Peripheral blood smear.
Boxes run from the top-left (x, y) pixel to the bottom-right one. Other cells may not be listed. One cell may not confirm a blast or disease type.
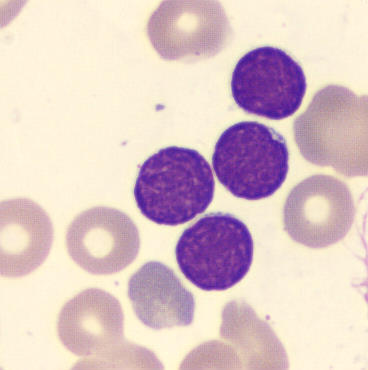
4 cells are marked: follicular lymphoma cell (4).
Follicular lymphoma cell: (131, 142) to (215, 227)
Follicular lymphoma cell: (173, 210) to (256, 292)
Follicular lymphoma cell: (210, 118) to (290, 201)
Follicular lymphoma cell: (228, 45) to (307, 119)